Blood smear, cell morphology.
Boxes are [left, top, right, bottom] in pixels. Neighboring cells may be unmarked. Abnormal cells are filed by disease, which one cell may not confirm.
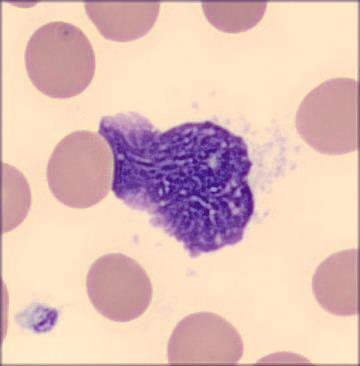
[102, 113, 259, 258]: lysed cell